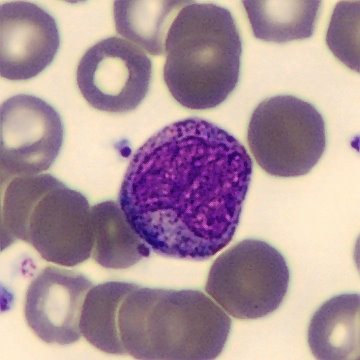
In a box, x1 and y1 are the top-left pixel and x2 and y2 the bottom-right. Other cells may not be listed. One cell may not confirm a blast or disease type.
Microscope photo of a blood film.
Myelocyte: x1=116 y1=115 x2=254 y2=262